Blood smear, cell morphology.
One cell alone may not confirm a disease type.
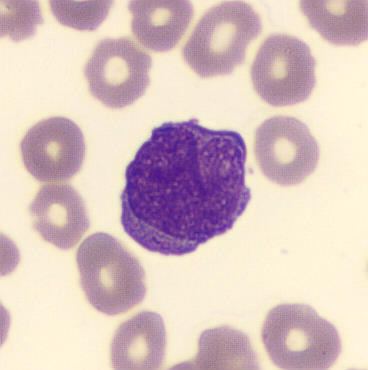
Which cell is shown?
Acute promyelocytic leukemia (AML-M3) cell.